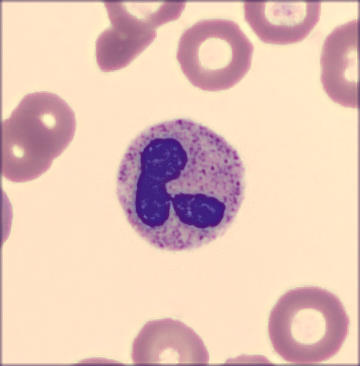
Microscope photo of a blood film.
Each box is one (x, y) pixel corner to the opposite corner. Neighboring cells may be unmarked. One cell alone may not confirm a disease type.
(114, 117) to (246, 254): neutrophil